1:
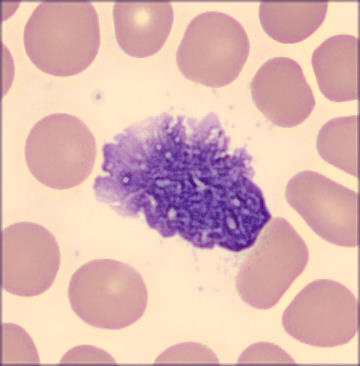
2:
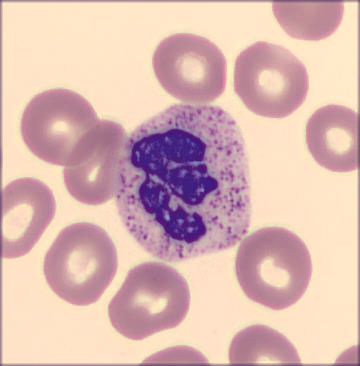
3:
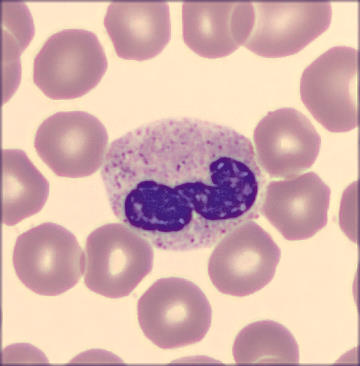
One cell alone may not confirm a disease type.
Stained blood films; one typed cell per picture, not always from one patient.
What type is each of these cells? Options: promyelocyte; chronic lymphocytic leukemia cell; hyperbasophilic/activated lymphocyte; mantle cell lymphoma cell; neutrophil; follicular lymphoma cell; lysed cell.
1: lysed cell
2: neutrophil
3: neutrophil